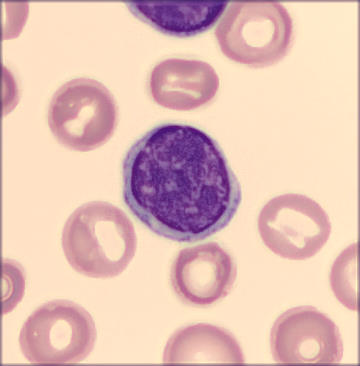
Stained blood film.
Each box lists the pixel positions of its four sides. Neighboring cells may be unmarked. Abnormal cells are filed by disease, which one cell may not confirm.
Chronic lymphocytic leukemia cell: left=121, top=121, right=241, bottom=243